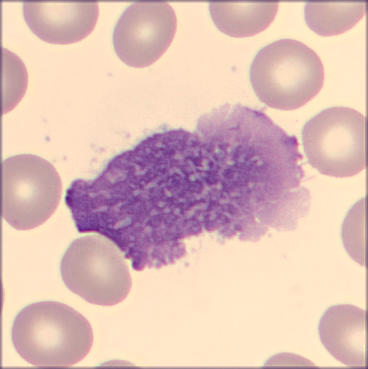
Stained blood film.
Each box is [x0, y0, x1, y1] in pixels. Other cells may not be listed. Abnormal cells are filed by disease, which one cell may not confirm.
Lysed cell: [67, 104, 308, 272]